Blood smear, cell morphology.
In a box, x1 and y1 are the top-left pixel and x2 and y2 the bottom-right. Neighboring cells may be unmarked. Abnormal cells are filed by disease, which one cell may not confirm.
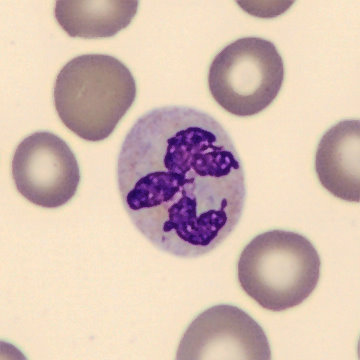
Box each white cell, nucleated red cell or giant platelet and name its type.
Neutrophil: x1=115 y1=104 x2=250 y2=260